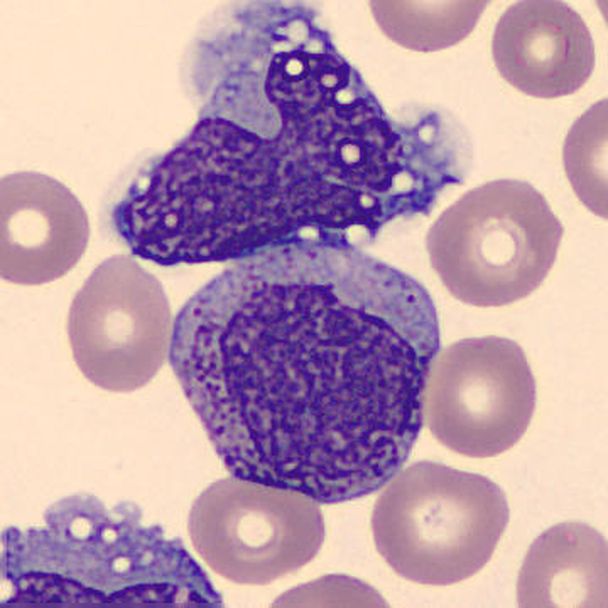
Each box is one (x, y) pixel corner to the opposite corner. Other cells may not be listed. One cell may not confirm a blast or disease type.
Peripheral blood smear.
Erythroblast or monocyte (labeled differently on repeated readings): (4, 24) to (480, 184)
Myelocyte: (166, 236) to (447, 506)